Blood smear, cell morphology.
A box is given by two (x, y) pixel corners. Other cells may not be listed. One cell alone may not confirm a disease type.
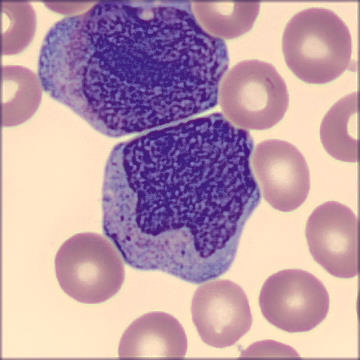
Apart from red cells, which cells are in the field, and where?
Acute promyelocytic leukemia (AML-M3) cell: (39, 1)-(229, 141)
Acute promyelocytic leukemia (AML-M3) cell: (99, 113)-(261, 285)